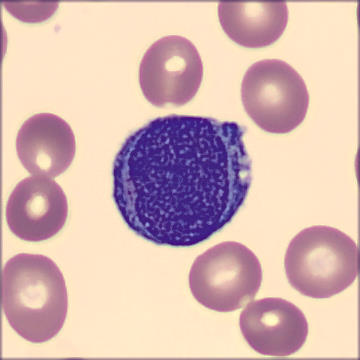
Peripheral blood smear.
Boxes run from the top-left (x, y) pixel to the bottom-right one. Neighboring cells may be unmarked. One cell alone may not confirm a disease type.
Acute promyelocytic leukemia (AML-M3) cell: (110, 112) to (254, 250)